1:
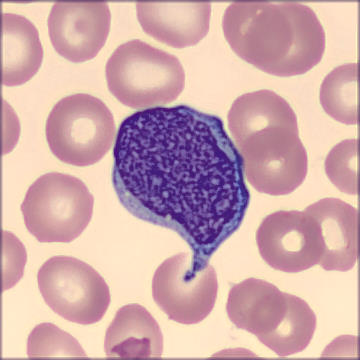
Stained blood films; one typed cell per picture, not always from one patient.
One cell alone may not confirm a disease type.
Undifferentiated blast.
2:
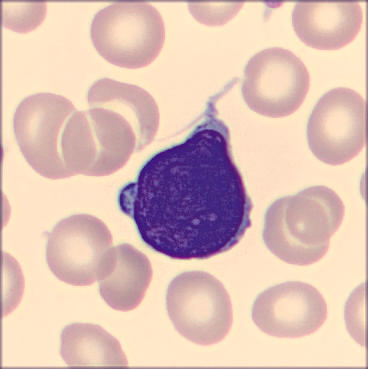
Sézary cell.
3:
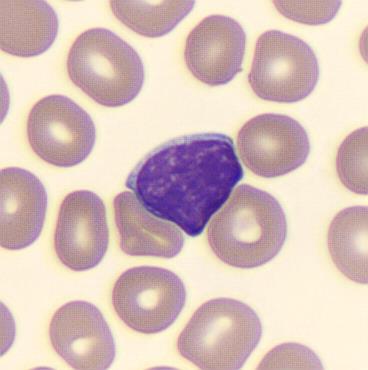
Chronic lymphocytic leukemia cell.
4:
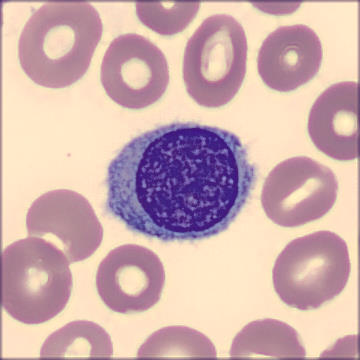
Mantle cell lymphoma cell.
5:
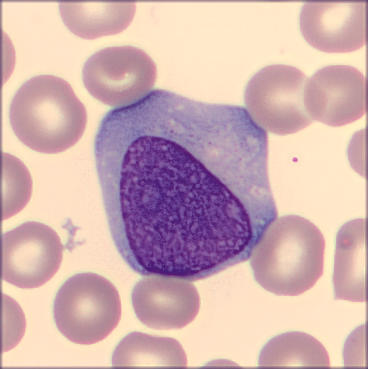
Hyperbasophilic/activated lymphocyte.
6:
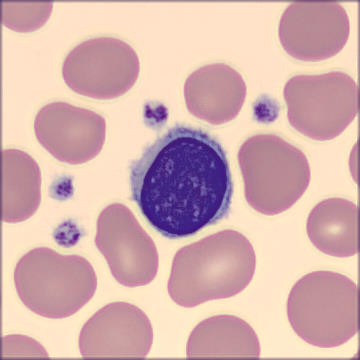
Chronic lymphocytic leukemia cell.